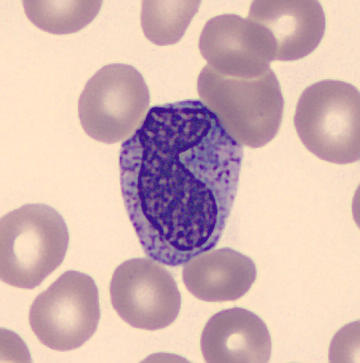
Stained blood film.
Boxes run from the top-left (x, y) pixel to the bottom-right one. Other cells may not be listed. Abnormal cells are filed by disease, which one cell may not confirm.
(116, 99) to (244, 267): metamyelocyte